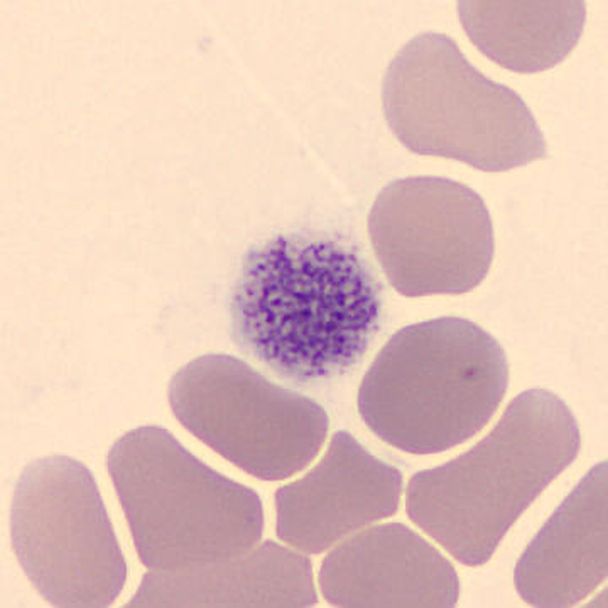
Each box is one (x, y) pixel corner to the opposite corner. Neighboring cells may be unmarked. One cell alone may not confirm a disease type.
Blood smear, cell morphology.
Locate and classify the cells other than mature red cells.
Giant platelet: (228, 223) to (382, 384)